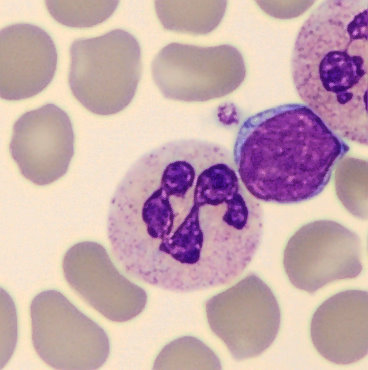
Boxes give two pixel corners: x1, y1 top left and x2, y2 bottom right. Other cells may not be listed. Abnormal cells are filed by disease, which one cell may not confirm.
Peripheral blood smear.
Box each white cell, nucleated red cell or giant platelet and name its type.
Neutrophil: x1=104 y1=136 x2=264 y2=295
Lymphocyte: x1=233 y1=101 x2=348 y2=207